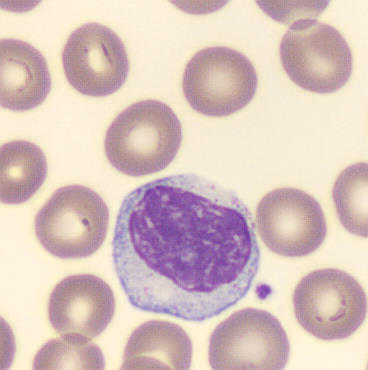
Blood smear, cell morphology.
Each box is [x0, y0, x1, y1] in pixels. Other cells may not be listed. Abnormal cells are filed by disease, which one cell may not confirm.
[108, 170, 262, 323]: large granular lymphocyte